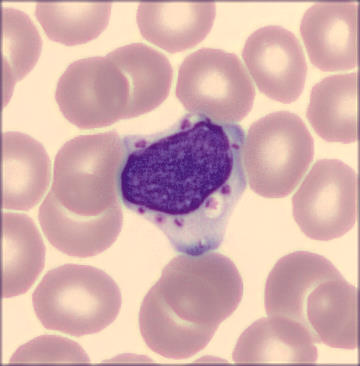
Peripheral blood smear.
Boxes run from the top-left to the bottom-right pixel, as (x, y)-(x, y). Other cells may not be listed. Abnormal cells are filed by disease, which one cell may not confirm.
Large granular lymphocyte: (118, 111)-(248, 253)